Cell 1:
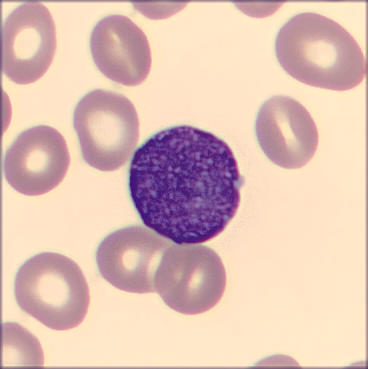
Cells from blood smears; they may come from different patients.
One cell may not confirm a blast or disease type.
Lymphoblast.
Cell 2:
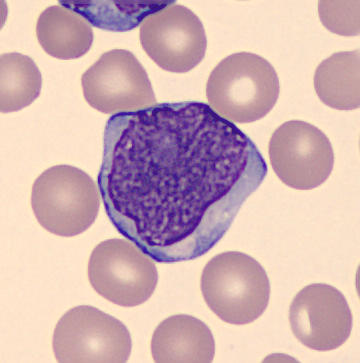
Lymphoblast.
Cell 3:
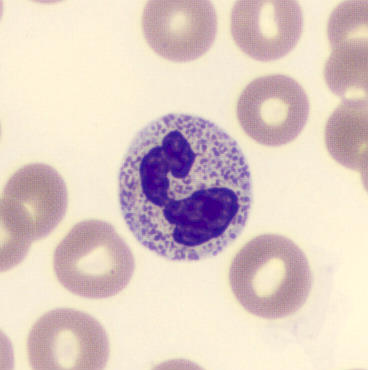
Neutrophil.
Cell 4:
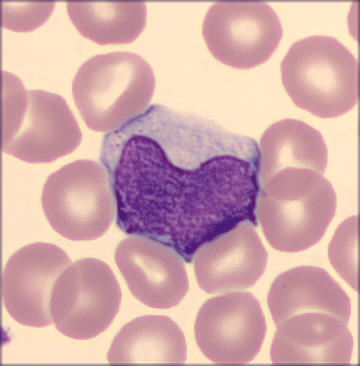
Monocyte.
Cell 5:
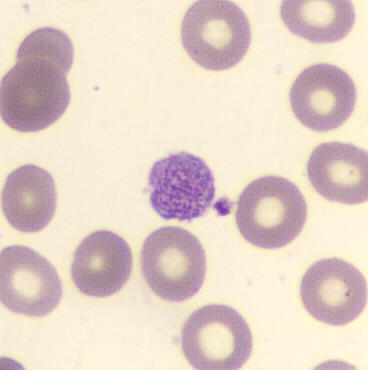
Giant platelet.
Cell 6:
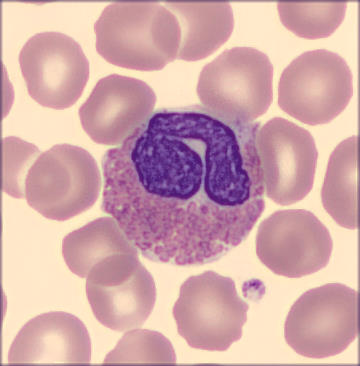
Eosinophil.